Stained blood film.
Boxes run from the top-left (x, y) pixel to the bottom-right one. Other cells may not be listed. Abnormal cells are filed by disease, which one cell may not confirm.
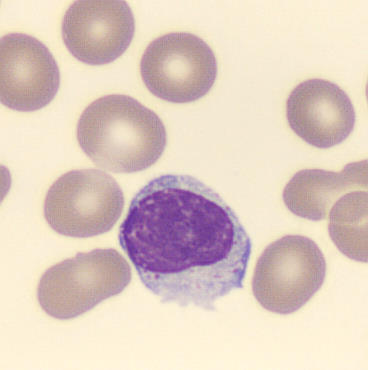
Large granular lymphocyte: (118, 169) to (254, 315)